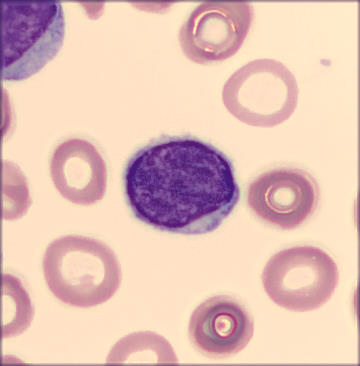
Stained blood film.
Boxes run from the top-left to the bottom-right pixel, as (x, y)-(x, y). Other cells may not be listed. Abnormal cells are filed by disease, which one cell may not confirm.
Chronic lymphocytic leukemia cell: (122, 133)-(239, 237)